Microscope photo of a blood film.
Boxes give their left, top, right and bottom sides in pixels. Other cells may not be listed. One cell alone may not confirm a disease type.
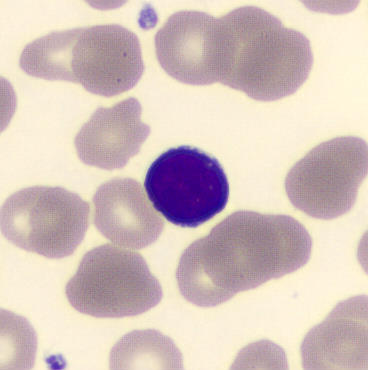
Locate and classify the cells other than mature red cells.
Chronic lymphocytic leukemia cell: left=141, top=142, right=232, bottom=228